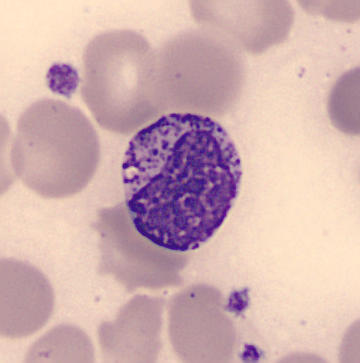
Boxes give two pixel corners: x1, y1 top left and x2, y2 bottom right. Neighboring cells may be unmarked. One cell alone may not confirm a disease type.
Peripheral blood smear.
Myelocyte: x1=119 y1=111 x2=244 y2=258